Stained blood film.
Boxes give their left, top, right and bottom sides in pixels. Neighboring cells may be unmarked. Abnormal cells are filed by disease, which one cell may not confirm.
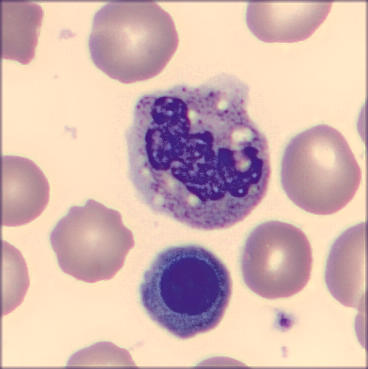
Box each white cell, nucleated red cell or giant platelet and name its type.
Neutrophil: left=103, top=70, right=263, bottom=227
Erythroblast: left=137, top=242, right=233, bottom=339